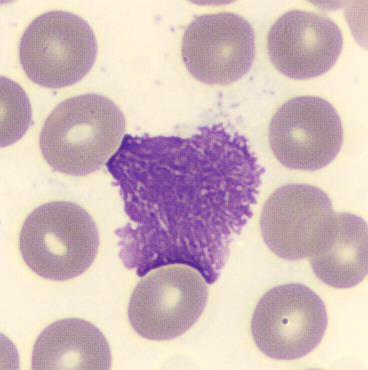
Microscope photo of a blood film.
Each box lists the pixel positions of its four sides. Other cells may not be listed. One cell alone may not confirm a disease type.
Lysed cell: left=104, top=117, right=264, bottom=288